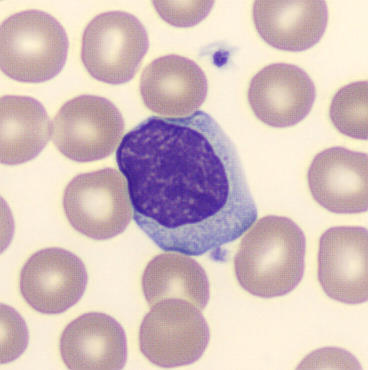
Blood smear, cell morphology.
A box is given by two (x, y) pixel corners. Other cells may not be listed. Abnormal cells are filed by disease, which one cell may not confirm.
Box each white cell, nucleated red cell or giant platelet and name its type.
Hyperbasophilic/activated lymphocyte: (115, 105)-(258, 259)